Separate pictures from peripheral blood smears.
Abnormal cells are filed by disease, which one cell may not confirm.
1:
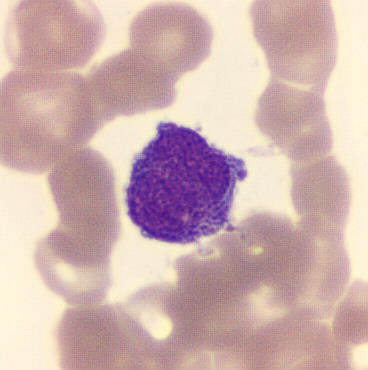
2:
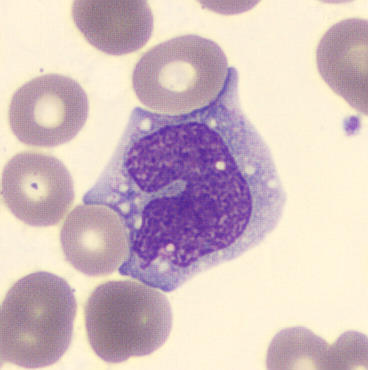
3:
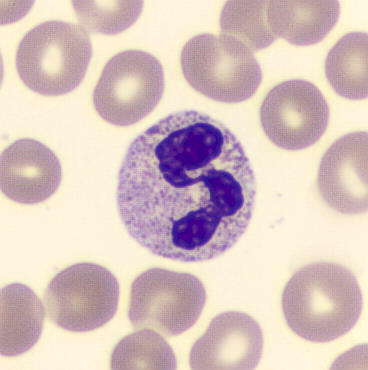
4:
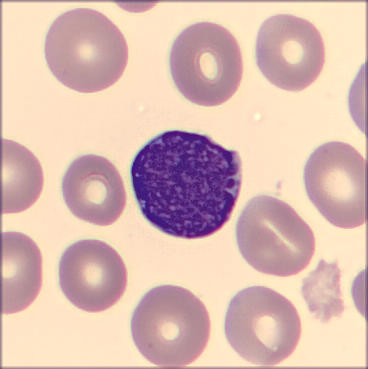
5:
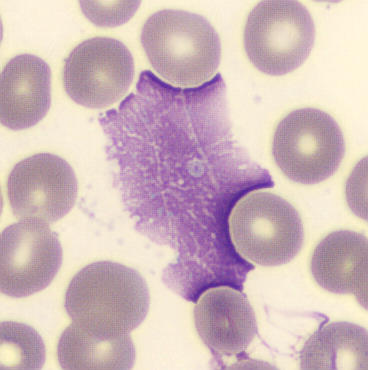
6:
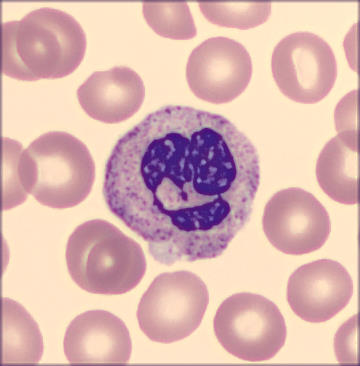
1: acute promyelocytic leukemia (AML-M3) cell
2: monocyte
3: neutrophil
4: lymphoblast
5: lysed cell
6: neutrophil